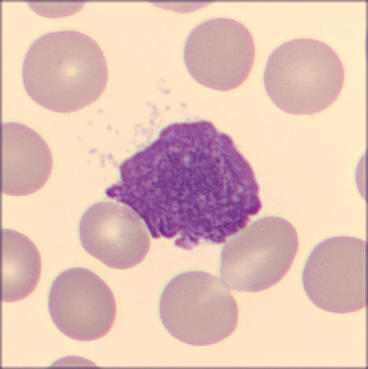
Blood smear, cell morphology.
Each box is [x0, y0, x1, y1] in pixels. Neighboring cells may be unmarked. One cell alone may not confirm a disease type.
Lysed cell: [106, 117, 261, 251]